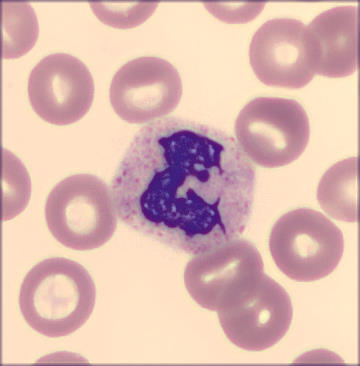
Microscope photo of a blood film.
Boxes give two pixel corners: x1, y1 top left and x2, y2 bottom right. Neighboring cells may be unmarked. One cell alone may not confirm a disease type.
x1=111 y1=115 x2=255 y2=257: neutrophil